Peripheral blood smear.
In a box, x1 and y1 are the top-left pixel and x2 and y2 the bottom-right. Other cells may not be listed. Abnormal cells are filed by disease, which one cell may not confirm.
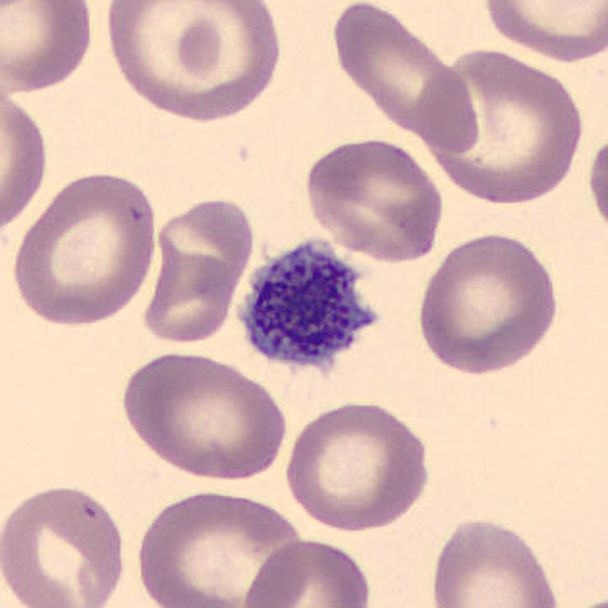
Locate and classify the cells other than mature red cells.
Giant platelet: x1=242 y1=239 x2=373 y2=370